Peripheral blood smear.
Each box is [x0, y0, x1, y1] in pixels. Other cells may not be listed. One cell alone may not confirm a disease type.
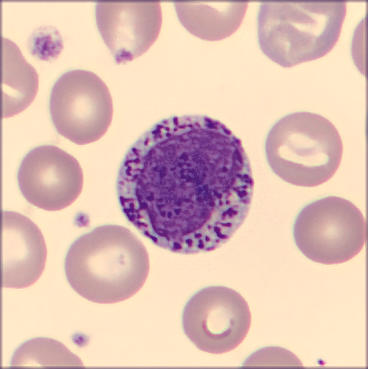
Basophil: [114, 110, 255, 256]